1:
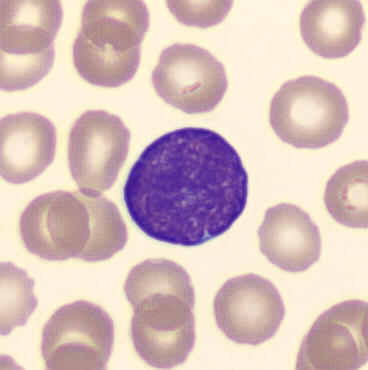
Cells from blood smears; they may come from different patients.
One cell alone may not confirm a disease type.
Mantle cell lymphoma cell.
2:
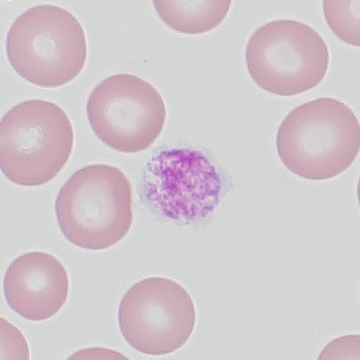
Giant platelet.